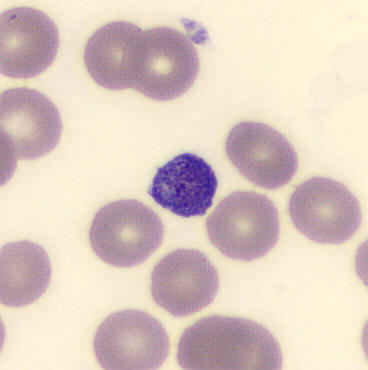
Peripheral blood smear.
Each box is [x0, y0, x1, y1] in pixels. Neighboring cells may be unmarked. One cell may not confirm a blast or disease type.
Giant platelet: [145, 150, 219, 217]